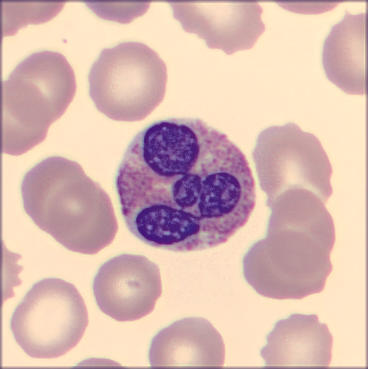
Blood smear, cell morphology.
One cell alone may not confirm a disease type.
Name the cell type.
This is an eosinophil.